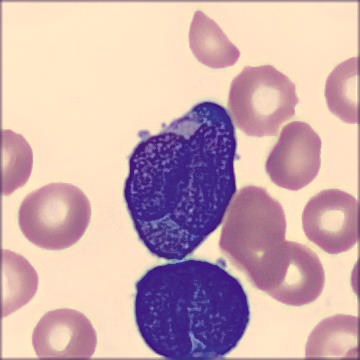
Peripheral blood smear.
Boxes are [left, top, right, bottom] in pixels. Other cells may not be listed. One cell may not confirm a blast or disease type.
Acute promyelocytic leukemia (AML-M3) cell: [123, 101, 240, 262]
Acute promyelocytic leukemia (AML-M3) cell: [131, 257, 252, 360]